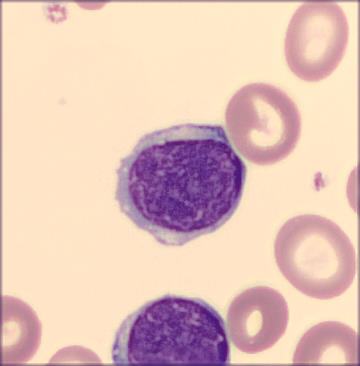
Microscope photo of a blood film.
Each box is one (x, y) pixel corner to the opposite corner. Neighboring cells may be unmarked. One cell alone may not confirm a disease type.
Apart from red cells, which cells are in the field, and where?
Chronic lymphocytic leukemia cell: (100, 276) to (237, 366)
Chronic lymphocytic leukemia cell: (114, 121) to (247, 247)